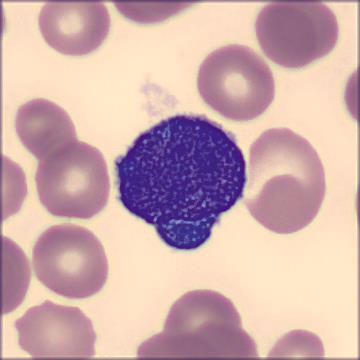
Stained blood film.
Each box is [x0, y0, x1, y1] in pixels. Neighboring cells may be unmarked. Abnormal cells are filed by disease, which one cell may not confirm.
Acute promyelocytic leukemia (AML-M3) cell: [111, 113, 247, 252]